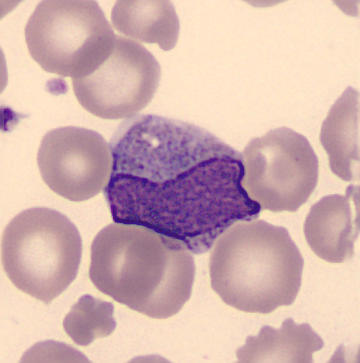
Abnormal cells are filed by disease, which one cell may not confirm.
Stained blood film.
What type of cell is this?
This is a metamyelocyte.